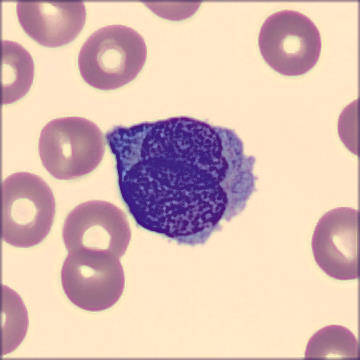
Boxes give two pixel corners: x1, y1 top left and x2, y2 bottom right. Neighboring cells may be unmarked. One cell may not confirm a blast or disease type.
Peripheral blood smear.
x1=108 y1=112 x2=256 y2=246: acute promyelocytic leukemia (AML-M3) cell